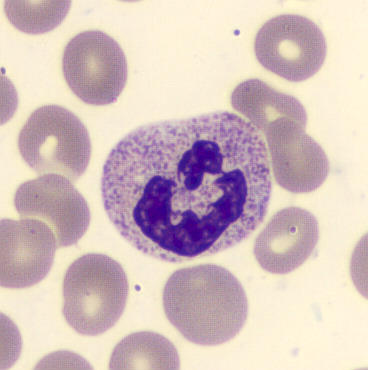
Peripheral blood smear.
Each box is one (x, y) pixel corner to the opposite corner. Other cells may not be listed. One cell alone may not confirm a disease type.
Neutrophil: (97, 109) to (275, 265)